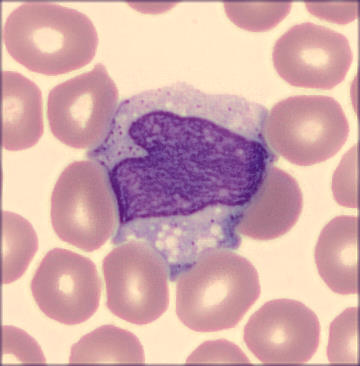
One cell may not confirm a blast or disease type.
Stained blood film.
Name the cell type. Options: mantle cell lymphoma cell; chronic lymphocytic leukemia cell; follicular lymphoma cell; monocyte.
Monocyte.